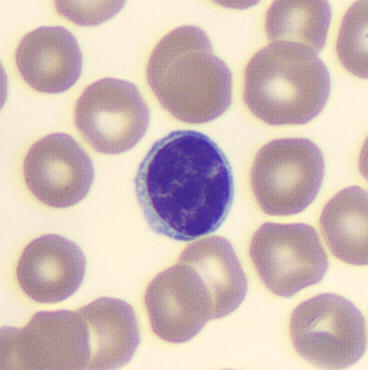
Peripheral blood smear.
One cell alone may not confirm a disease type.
This is a chronic lymphocytic leukemia cell.